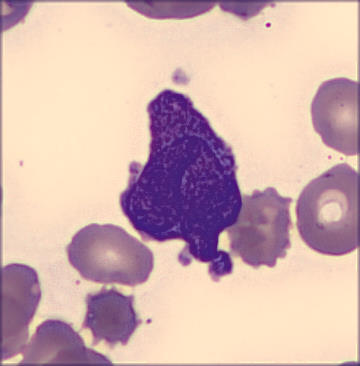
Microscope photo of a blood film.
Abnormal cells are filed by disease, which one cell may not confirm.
Cell type: acute promyelocytic leukemia (AML-M3) cell.